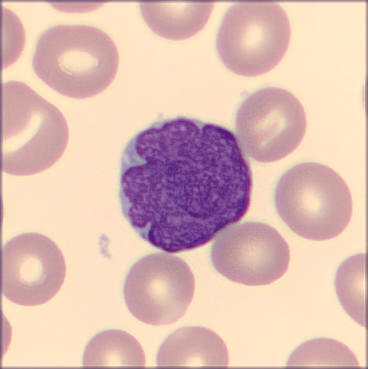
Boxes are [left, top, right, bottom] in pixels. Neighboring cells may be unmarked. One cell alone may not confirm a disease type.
Stained blood film.
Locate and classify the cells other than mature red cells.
Lymphoblast: [116, 112, 252, 254]